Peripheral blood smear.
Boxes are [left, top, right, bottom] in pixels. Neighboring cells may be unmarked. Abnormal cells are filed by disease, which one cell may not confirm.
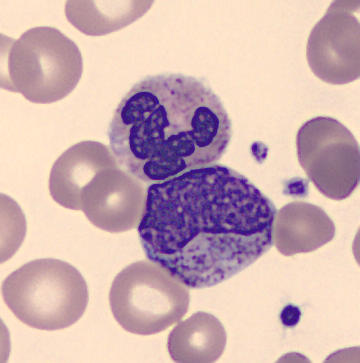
[85, 65, 241, 169]: neutrophil
[134, 163, 275, 289]: myelocyte